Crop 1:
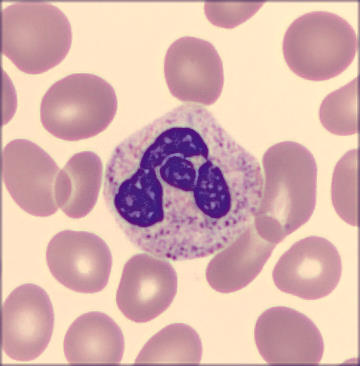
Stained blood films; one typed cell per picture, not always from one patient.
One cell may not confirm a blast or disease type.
Neutrophil.
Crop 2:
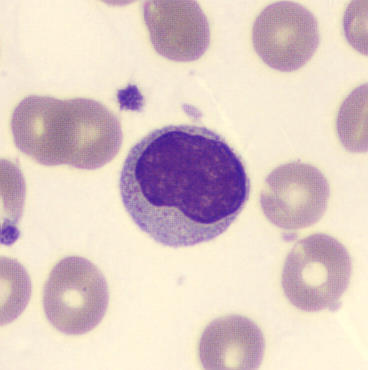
Large granular lymphocyte.
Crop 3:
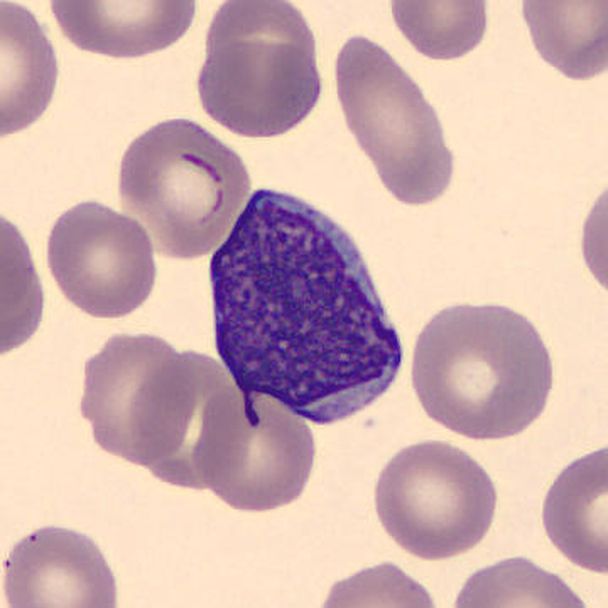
Undifferentiated blast.